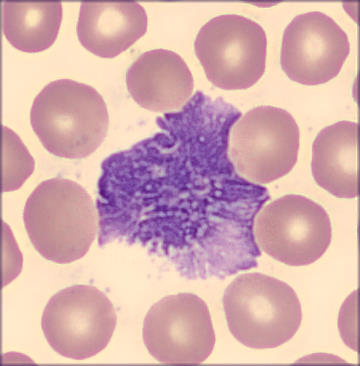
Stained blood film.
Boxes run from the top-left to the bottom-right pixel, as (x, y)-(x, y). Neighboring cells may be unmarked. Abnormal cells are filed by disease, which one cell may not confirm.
Lysed cell: (92, 91)-(267, 286)